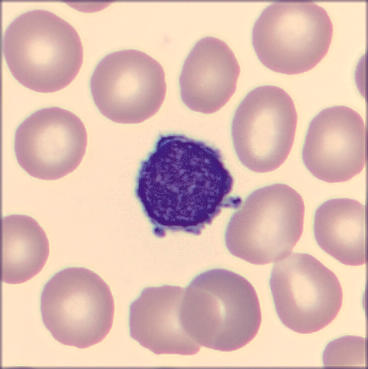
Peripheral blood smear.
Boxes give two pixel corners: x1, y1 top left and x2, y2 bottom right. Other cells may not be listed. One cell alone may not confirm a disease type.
Lymphocyte: x1=133 y1=130 x2=232 y2=236